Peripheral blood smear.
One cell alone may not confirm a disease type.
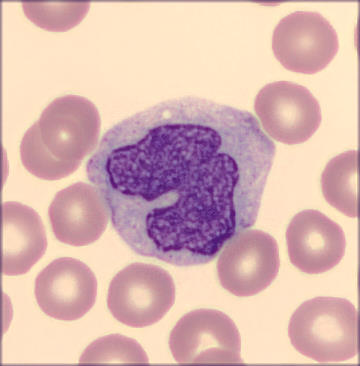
Cell type: monocyte.